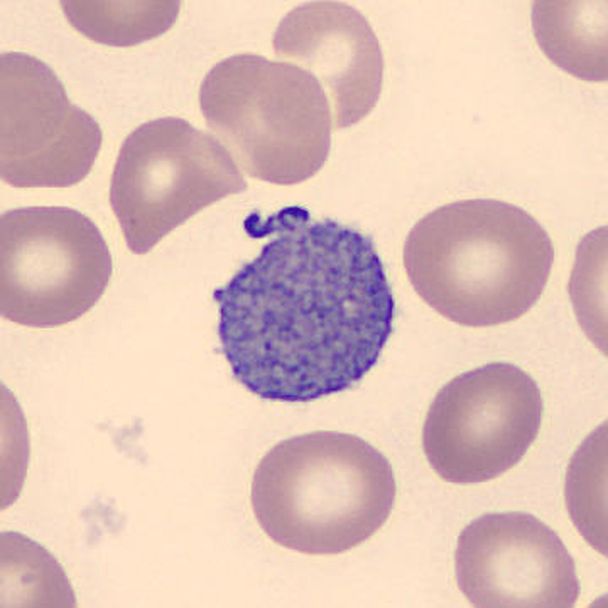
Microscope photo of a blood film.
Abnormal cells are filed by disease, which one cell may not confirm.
Classified as a giant platelet.